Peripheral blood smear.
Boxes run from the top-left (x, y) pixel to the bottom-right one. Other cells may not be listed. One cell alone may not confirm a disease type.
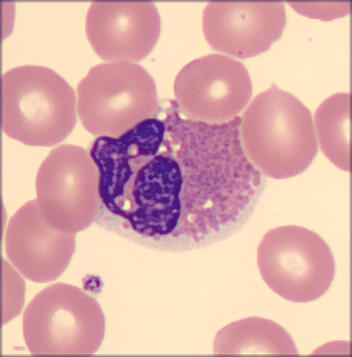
(88, 96) to (260, 255): eosinophil